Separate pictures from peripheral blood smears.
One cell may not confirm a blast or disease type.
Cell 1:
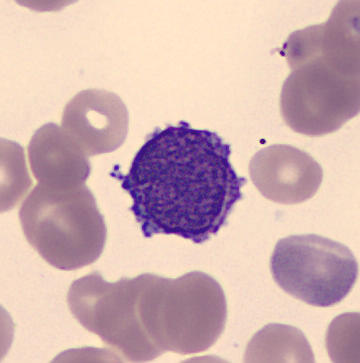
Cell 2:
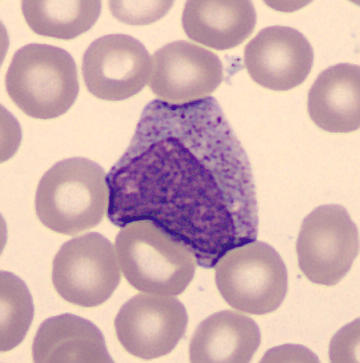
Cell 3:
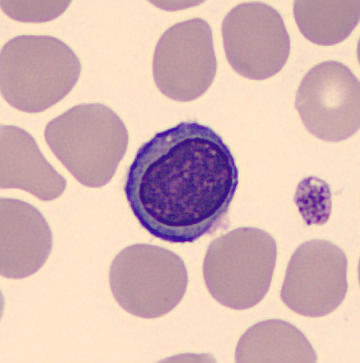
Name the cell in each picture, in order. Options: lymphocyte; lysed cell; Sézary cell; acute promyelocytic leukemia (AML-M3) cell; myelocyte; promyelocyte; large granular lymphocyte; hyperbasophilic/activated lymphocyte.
Cell 1: acute promyelocytic leukemia (AML-M3) cell
Cell 2: myelocyte
Cell 3: lymphocyte